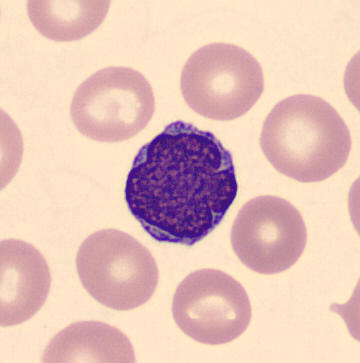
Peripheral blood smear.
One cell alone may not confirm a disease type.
The cell is a marginal zone lymphoma cell.